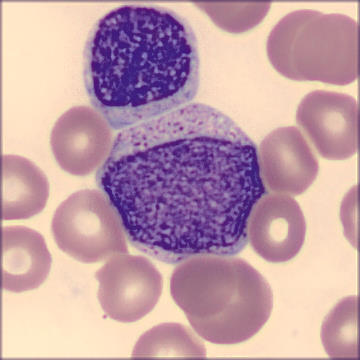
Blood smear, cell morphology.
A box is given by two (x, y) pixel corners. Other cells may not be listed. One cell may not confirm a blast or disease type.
Myelocyte: (42, 0)-(227, 97)
Acute promyelocytic leukemia (AML-M3) cell: (96, 103)-(264, 265)